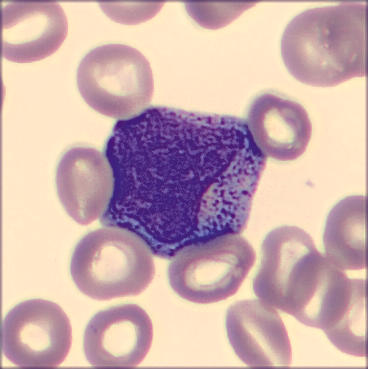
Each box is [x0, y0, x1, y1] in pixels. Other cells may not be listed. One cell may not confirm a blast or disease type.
Blood smear, cell morphology.
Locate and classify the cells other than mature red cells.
Promyelocyte: [93, 102, 267, 259]